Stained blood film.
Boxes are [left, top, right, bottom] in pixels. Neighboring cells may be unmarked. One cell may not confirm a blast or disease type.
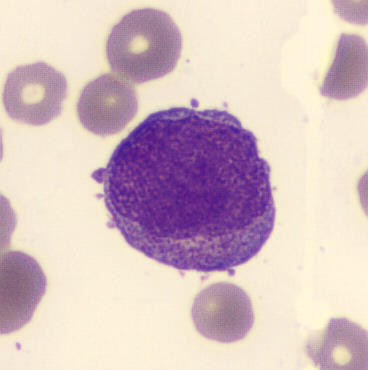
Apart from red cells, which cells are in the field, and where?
Acute promyelocytic leukemia (AML-M3) cell: [95, 102, 279, 277]